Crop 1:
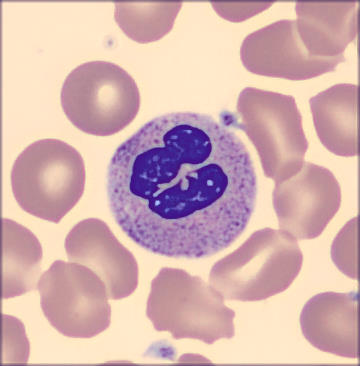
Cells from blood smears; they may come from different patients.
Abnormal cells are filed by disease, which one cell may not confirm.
Neutrophil.
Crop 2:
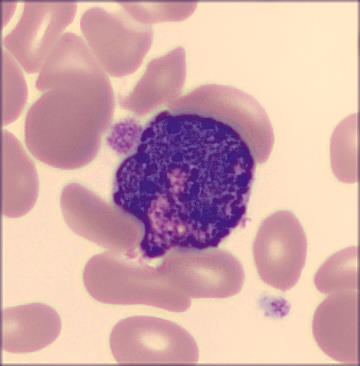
Basophil.
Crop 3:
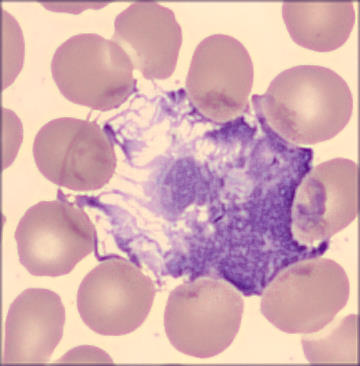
Lysed cell.
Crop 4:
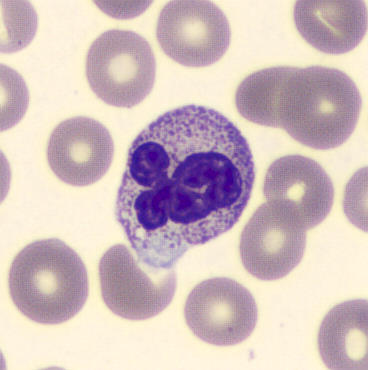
Neutrophil.
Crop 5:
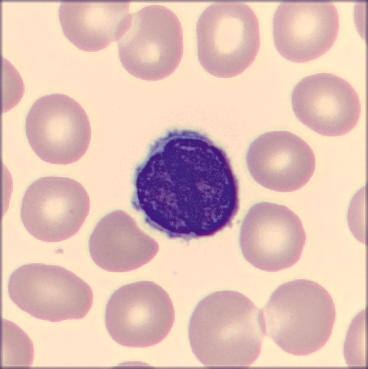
Sézary cell.
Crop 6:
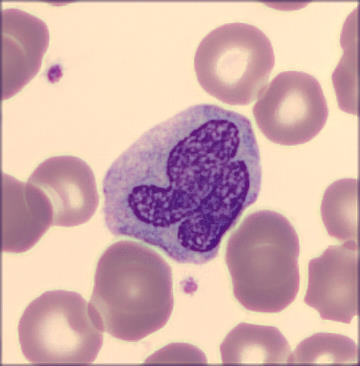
Monocyte.
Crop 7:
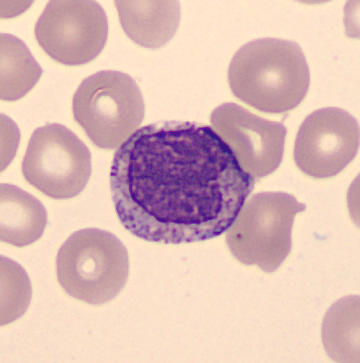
Myelocyte.
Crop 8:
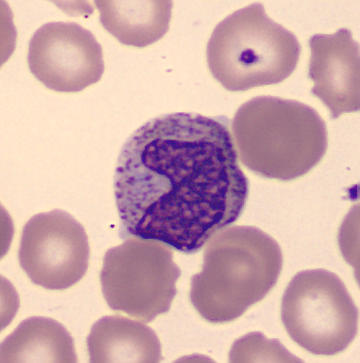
Metamyelocyte.